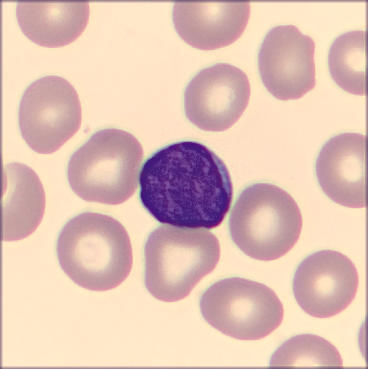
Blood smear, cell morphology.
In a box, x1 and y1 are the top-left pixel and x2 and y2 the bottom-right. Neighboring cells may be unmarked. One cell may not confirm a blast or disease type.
Chronic lymphocytic leukemia cell: x1=136 y1=137 x2=235 y2=229